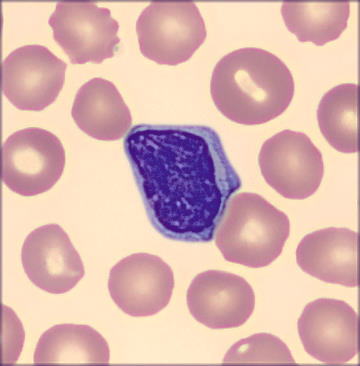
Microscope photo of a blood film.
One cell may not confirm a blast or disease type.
Lymphocyte.